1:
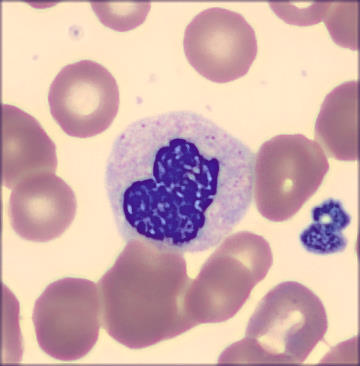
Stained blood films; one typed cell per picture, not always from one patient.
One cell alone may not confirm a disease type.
Neutrophil.
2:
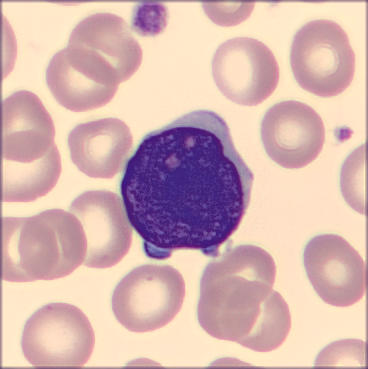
Sézary cell.
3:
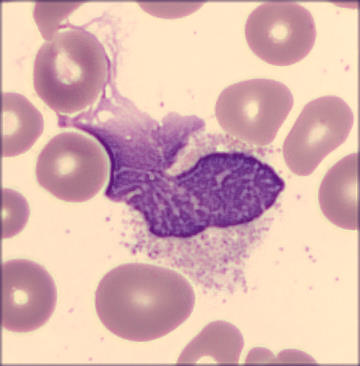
Lysed cell.
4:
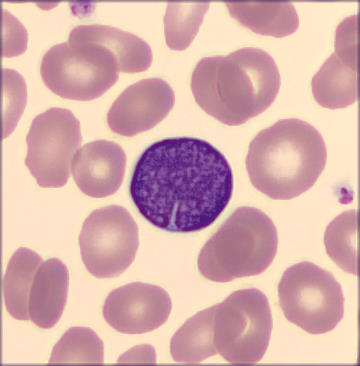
Lymphoblast.